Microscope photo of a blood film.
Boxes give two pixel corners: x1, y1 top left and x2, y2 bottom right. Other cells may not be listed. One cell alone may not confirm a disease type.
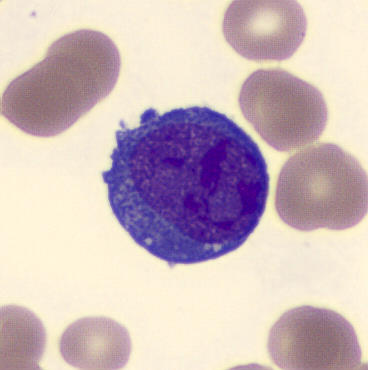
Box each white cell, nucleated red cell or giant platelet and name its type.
Monoblast: x1=102 y1=101 x2=271 y2=267